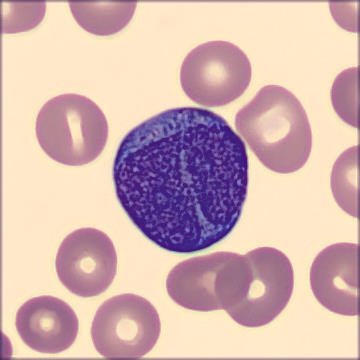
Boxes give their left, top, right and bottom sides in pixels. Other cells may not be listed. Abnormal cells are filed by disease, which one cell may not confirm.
Peripheral blood smear.
Acute promyelocytic leukemia (AML-M3) cell: left=111, top=104, right=250, bottom=252